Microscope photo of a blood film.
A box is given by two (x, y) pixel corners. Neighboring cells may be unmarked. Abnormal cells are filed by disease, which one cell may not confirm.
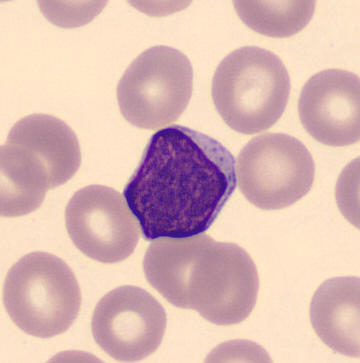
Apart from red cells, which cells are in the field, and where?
Chronic lymphocytic leukemia cell: (123, 123)-(236, 241)